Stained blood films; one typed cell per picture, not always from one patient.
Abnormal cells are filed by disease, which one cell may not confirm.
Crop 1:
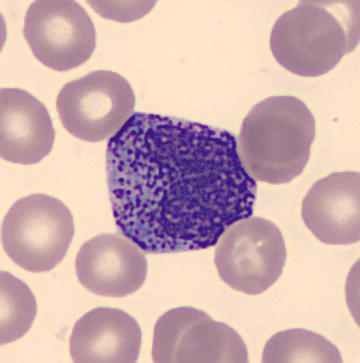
Promyelocyte.
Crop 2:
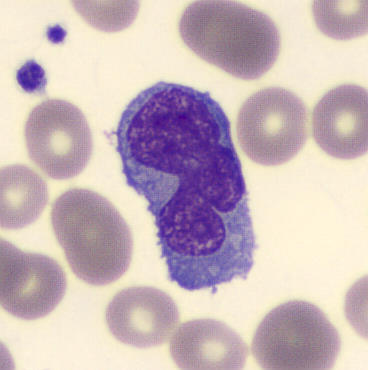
Monocyte.